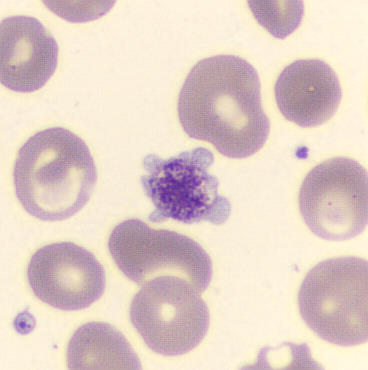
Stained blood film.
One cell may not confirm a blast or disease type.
This is a giant platelet.